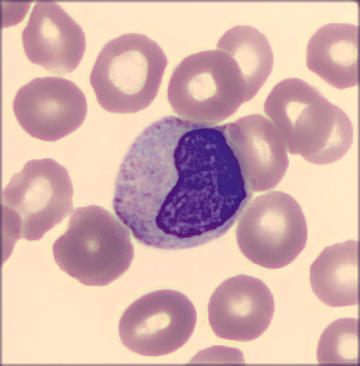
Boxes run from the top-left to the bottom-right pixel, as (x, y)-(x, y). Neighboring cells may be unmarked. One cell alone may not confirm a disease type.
Stained blood film.
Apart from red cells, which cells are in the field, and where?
Metamyelocyte: (111, 116)-(247, 252)